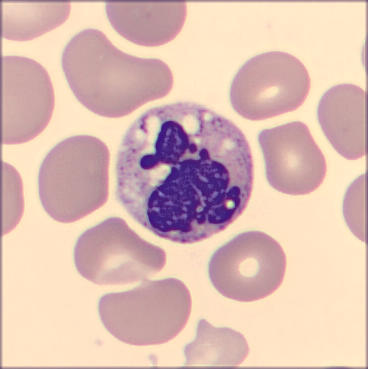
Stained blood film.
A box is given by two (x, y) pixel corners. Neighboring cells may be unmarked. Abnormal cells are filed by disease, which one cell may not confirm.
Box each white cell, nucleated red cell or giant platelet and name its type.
Neutrophil: (112, 99)-(255, 246)